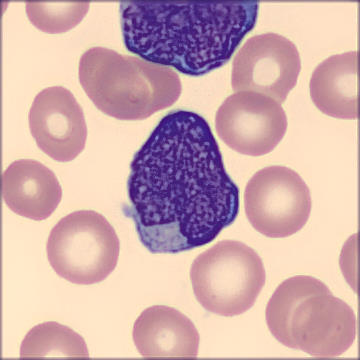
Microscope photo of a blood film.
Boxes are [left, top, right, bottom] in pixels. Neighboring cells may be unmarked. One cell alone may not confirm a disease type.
Undifferentiated blast: [120, 0, 258, 75]
Undifferentiated blast: [124, 109, 240, 255]